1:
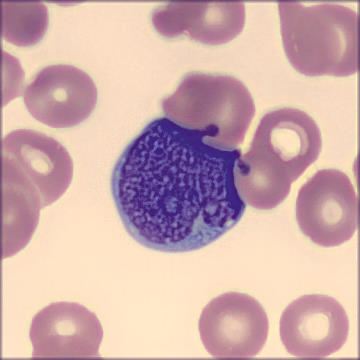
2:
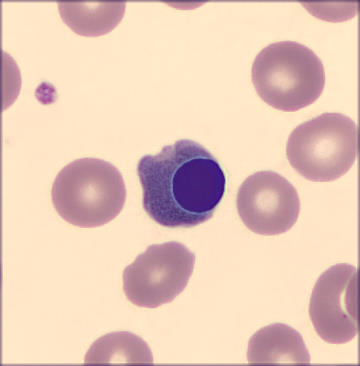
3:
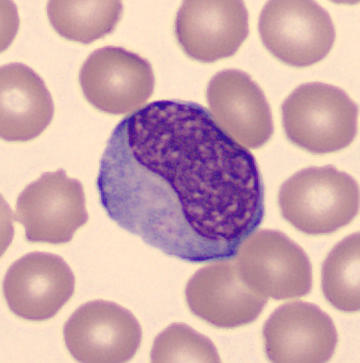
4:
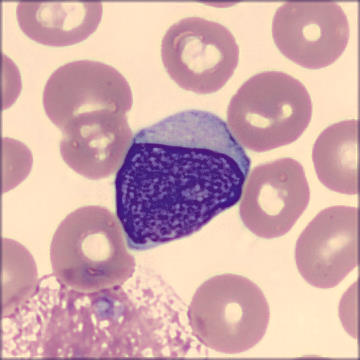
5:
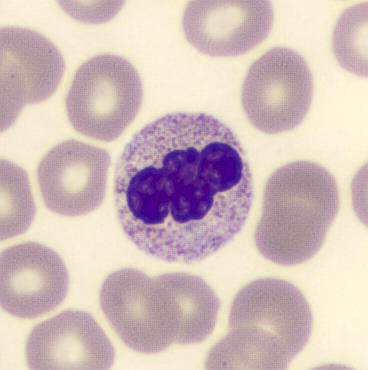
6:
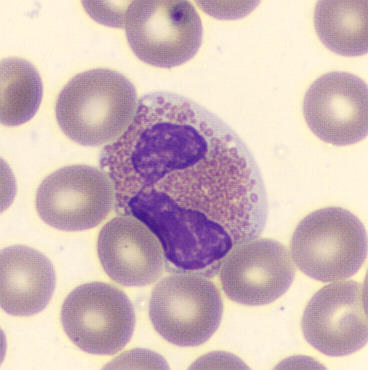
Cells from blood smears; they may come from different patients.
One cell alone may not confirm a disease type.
1: undifferentiated blast
2: erythroblast
3: hyperbasophilic/activated lymphocyte
4: undifferentiated blast
5: neutrophil
6: eosinophil